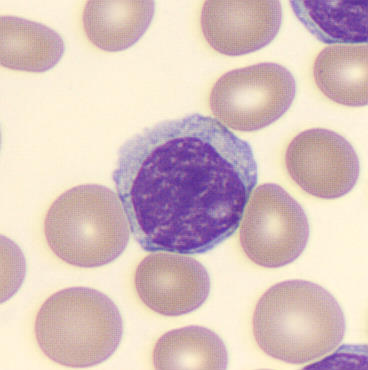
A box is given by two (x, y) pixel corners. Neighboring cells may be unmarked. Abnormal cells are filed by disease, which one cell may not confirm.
Blood smear, cell morphology.
Mantle cell lymphoma cell: (112, 108)-(260, 258)